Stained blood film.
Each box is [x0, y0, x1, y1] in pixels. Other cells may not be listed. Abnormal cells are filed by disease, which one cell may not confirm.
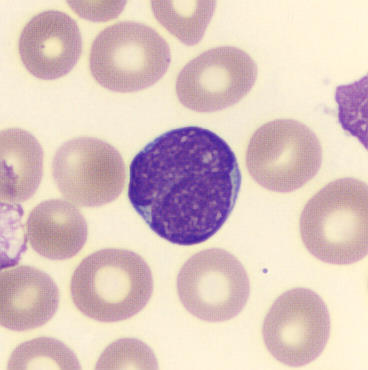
[126, 124, 243, 247]: mantle cell lymphoma cell